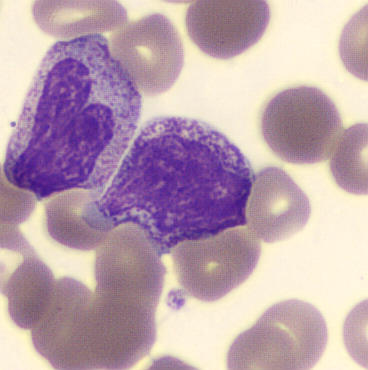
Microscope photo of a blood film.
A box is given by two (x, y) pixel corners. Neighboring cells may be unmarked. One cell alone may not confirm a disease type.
(98, 113)-(255, 256): myelocyte